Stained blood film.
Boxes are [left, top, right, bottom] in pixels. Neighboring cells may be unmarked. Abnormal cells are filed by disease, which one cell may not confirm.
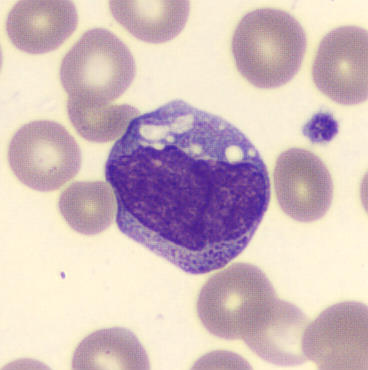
[101, 98, 273, 276]: monocyte